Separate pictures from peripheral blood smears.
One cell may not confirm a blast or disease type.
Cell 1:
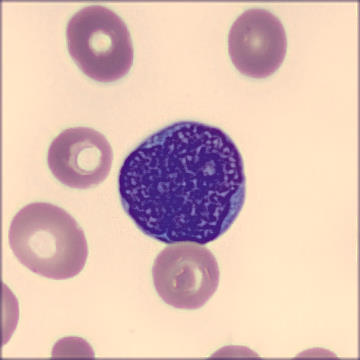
Undifferentiated blast.
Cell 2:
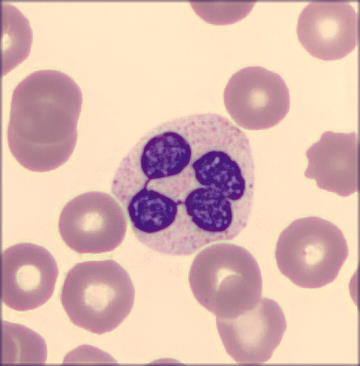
Neutrophil.
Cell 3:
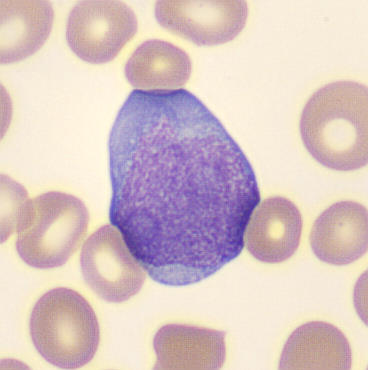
Undifferentiated blast.